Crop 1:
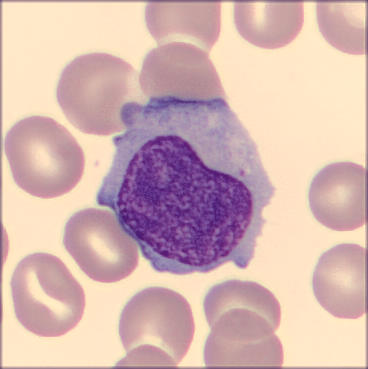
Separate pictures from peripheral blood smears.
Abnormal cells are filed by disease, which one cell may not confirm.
Marginal zone lymphoma cell.
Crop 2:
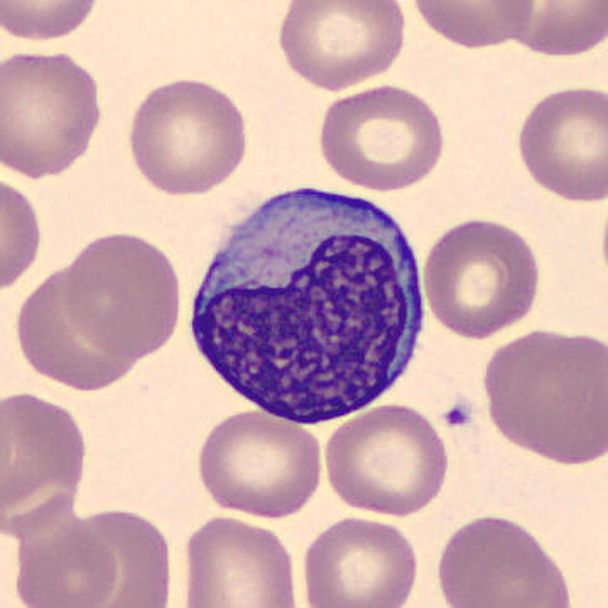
Marginal zone lymphoma cell.